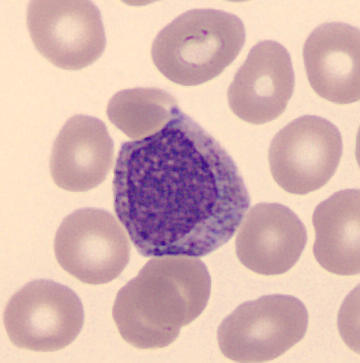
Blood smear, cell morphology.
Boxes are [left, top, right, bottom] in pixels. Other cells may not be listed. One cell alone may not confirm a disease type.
Myelocyte: [109, 111, 249, 259]